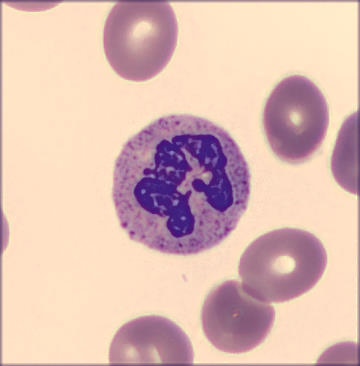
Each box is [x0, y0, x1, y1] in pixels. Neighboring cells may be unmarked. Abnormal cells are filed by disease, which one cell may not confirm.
Peripheral blood smear.
Neutrophil: [110, 112, 253, 259]